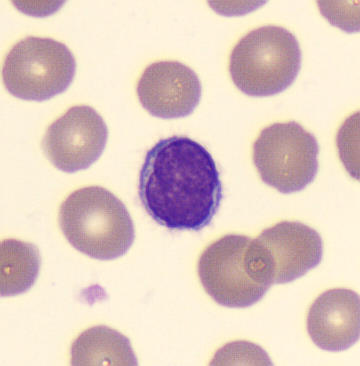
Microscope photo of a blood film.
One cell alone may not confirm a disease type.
Cell type: lymphocyte.